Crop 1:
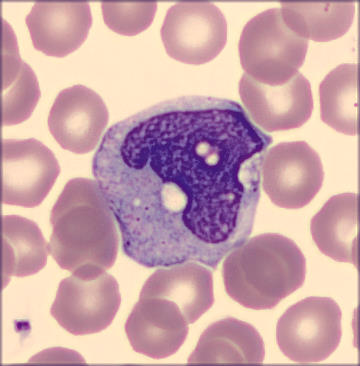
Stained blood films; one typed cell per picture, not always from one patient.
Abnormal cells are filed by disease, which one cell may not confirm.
Monocyte.
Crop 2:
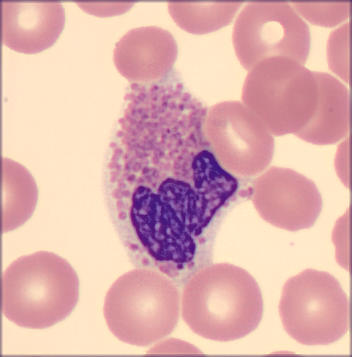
Eosinophil.